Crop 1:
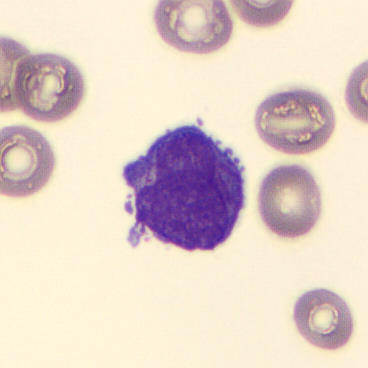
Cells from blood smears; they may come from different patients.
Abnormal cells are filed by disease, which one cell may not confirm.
Acute promyelocytic leukemia (AML-M3) cell.
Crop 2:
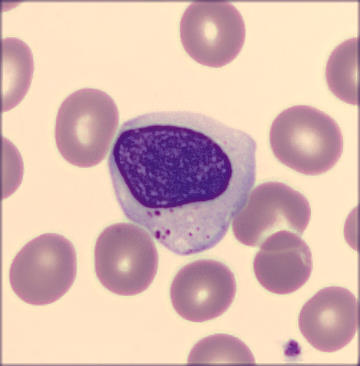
Large granular lymphocyte.
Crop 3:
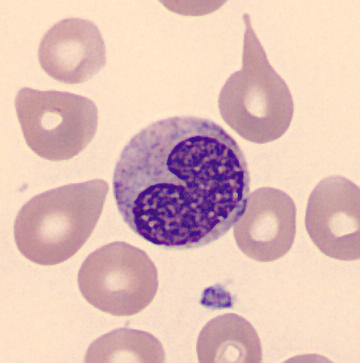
Metamyelocyte.